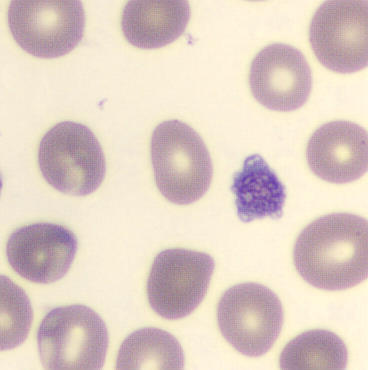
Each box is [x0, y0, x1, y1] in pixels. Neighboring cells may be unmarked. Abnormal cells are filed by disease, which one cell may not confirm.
Stained blood film.
[224, 145, 294, 224]: giant platelet